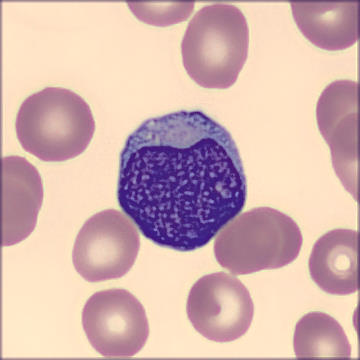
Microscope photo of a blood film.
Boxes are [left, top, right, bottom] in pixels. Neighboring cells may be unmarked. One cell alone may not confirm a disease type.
Lymphoblast: [115, 106, 249, 252]